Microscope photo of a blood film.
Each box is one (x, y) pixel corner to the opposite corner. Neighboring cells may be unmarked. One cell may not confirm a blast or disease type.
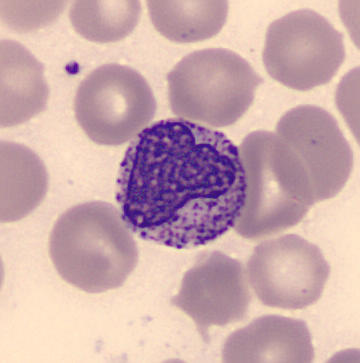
(114, 117) to (249, 250): metamyelocyte